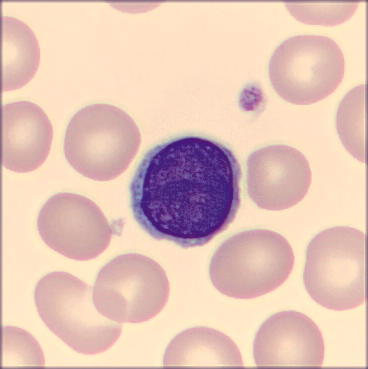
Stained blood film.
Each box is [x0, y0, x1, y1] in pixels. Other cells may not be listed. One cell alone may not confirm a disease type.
Sézary cell: [128, 133, 241, 247]